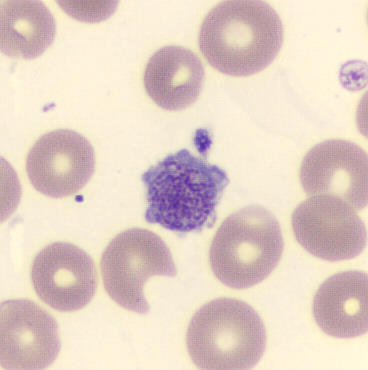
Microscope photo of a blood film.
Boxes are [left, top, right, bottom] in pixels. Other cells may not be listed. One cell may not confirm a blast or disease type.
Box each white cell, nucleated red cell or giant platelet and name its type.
Giant platelet: [138, 147, 229, 236]